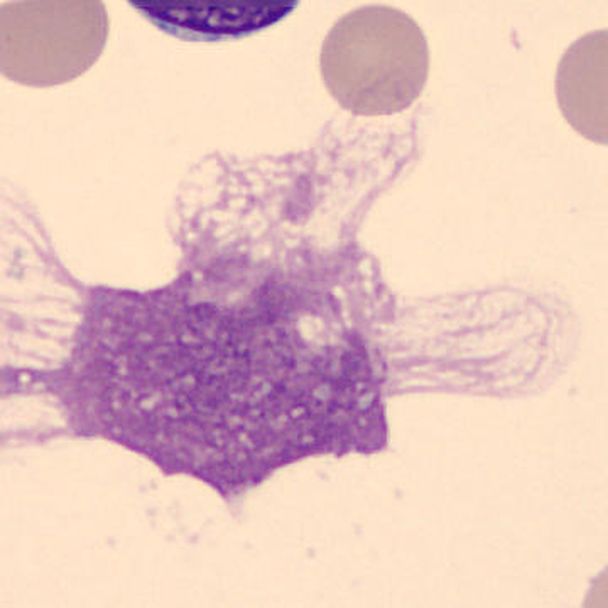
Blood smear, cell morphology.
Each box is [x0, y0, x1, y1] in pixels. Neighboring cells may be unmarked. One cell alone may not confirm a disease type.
[72, 145, 399, 492]: lysed cell